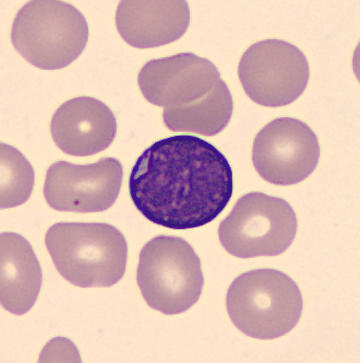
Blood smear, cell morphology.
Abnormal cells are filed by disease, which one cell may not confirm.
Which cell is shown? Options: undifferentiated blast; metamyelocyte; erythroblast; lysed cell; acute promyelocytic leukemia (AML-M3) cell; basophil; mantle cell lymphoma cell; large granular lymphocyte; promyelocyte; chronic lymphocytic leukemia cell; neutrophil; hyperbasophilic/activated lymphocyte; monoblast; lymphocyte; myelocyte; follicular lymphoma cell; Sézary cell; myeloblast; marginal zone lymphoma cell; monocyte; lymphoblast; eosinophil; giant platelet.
Lymphoblast.